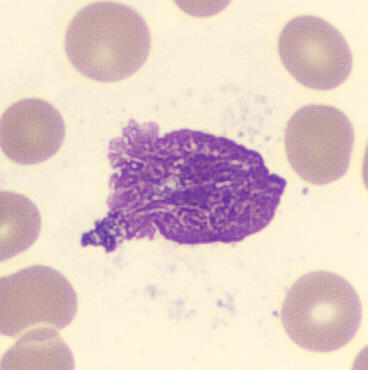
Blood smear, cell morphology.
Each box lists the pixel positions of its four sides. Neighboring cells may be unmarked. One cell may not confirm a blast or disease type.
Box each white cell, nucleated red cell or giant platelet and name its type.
Lysed cell: left=89, top=122, right=285, bottom=251